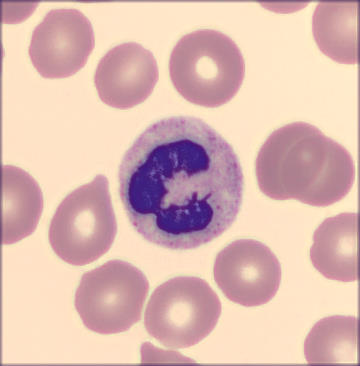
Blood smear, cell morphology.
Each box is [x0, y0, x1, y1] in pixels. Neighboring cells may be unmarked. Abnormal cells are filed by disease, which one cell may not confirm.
Neutrophil: [117, 116, 245, 251]